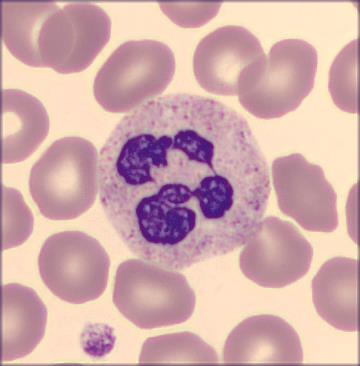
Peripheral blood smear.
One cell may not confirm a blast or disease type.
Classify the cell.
Neutrophil.